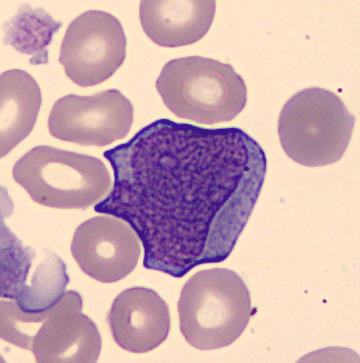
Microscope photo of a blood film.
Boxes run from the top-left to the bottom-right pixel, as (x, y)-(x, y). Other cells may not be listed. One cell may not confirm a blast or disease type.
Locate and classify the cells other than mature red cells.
Myeloblast: (95, 117)-(266, 279)